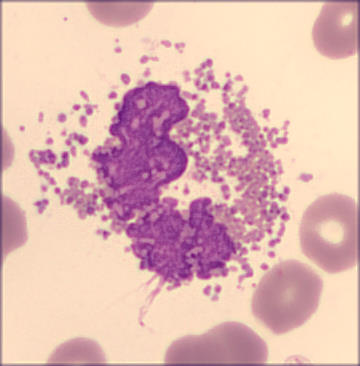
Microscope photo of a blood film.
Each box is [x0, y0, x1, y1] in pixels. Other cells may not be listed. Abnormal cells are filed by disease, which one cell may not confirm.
Lysed cell: [93, 73, 283, 290]